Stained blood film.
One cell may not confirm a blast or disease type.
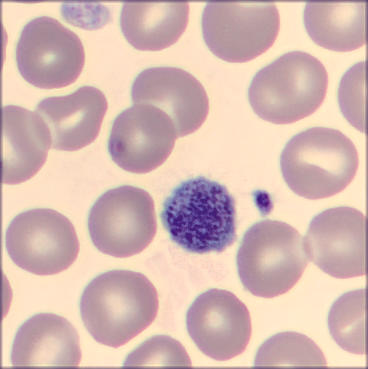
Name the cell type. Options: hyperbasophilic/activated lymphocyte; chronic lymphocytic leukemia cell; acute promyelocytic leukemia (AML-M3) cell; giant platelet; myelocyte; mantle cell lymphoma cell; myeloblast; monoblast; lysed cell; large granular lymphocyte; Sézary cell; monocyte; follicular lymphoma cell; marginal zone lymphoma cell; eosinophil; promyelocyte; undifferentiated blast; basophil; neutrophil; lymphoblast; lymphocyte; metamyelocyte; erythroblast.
The cell is a giant platelet.